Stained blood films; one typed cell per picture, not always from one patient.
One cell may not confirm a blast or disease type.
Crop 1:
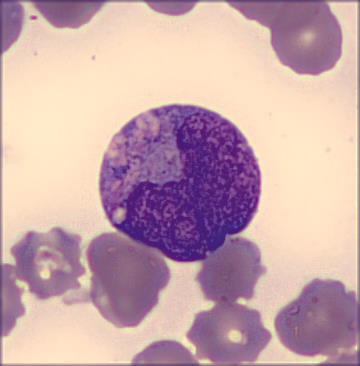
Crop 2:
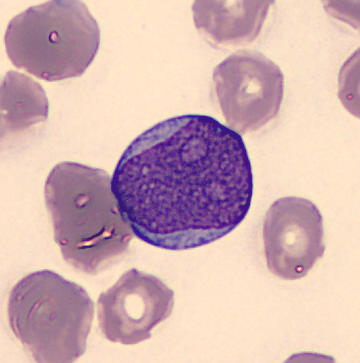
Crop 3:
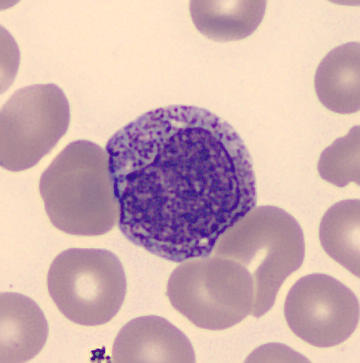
Crop 1: acute promyelocytic leukemia (AML-M3) cell
Crop 2: myeloblast
Crop 3: myelocyte